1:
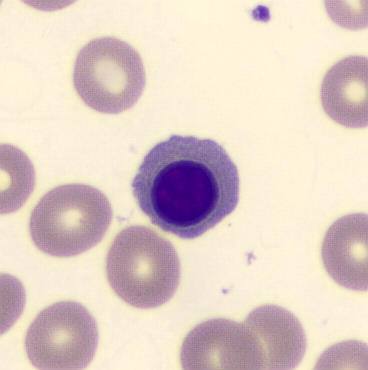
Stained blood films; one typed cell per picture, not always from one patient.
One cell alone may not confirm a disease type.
Erythroblast.
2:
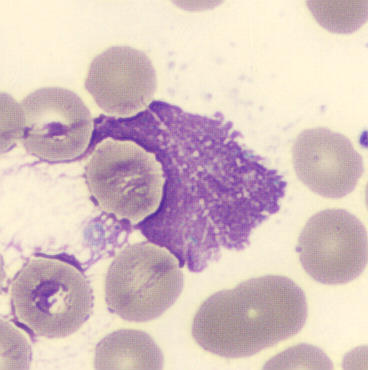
Lysed cell.
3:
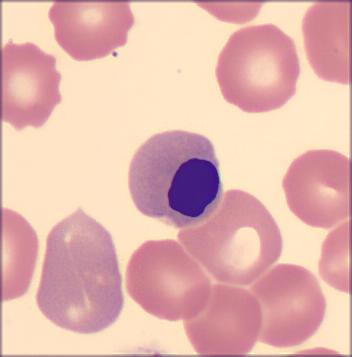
Erythroblast.
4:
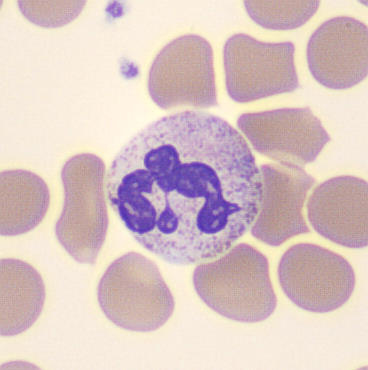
Neutrophil.